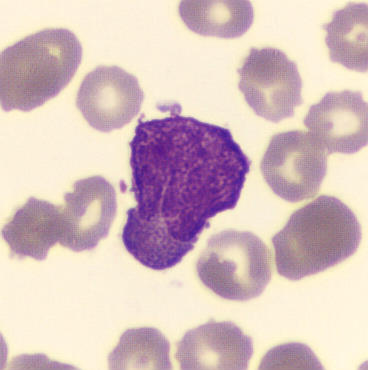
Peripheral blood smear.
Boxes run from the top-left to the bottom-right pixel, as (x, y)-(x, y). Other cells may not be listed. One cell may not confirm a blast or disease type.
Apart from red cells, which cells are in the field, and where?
Acute promyelocytic leukemia (AML-M3) cell: (123, 100)-(251, 269)